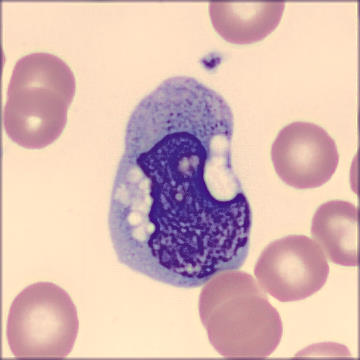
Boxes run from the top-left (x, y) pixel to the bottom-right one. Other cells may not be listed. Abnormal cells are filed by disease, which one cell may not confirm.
Stained blood film.
Monocyte: (107, 75) to (253, 290)